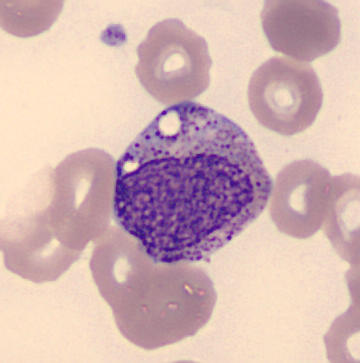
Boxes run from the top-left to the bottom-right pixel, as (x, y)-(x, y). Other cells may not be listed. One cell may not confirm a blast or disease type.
Blood smear, cell morphology.
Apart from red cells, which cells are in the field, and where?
Myelocyte: (112, 99)-(272, 266)